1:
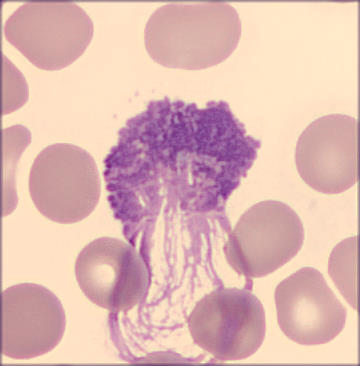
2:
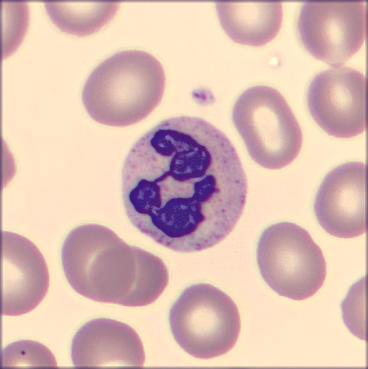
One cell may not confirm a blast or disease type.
Separate pictures from peripheral blood smears.
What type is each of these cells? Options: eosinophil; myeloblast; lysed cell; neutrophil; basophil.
1: lysed cell
2: neutrophil